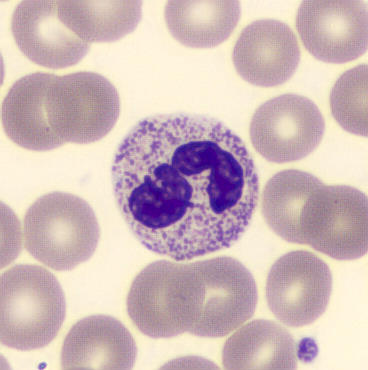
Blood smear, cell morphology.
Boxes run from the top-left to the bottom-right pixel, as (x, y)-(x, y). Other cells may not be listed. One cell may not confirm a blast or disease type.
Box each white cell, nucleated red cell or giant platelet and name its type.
Neutrophil: (109, 107)-(261, 260)